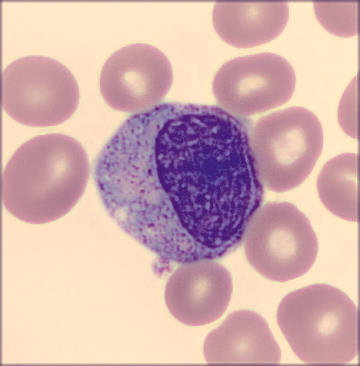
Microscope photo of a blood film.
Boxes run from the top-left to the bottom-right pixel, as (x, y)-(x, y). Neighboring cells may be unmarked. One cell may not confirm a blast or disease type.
Myelocyte: (93, 99)-(264, 270)